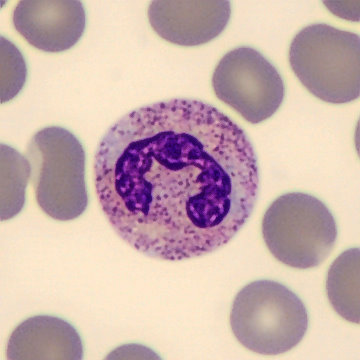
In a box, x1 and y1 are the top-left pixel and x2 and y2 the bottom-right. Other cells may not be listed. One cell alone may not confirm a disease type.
Microscope photo of a blood film.
Neutrophil: x1=93 y1=94 x2=261 y2=265